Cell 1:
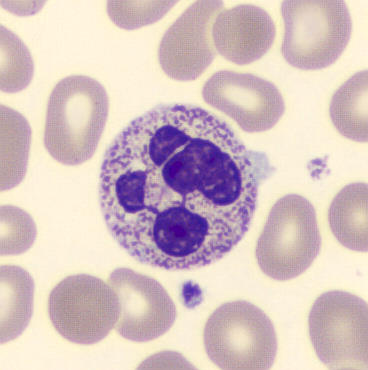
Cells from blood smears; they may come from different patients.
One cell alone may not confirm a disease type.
Neutrophil.
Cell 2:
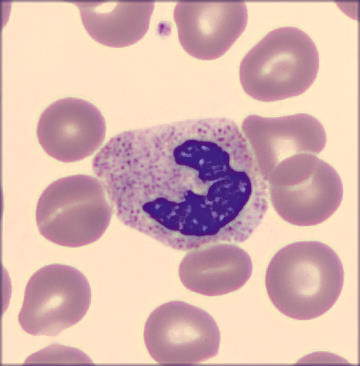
Neutrophil.